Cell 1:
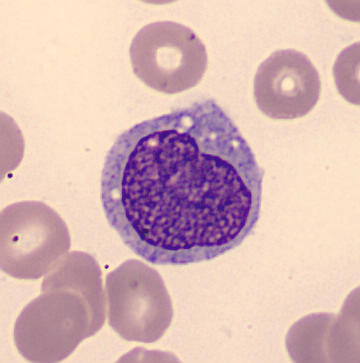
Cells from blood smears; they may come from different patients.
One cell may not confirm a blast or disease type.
Monoblast.
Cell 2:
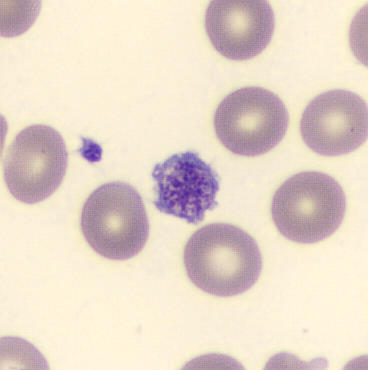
Giant platelet.
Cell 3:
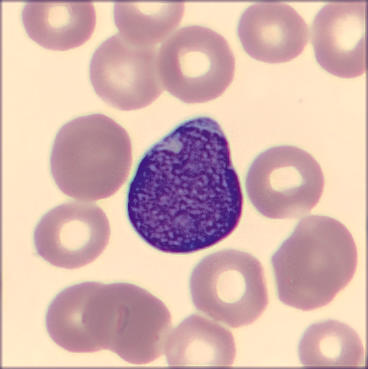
Undifferentiated blast.
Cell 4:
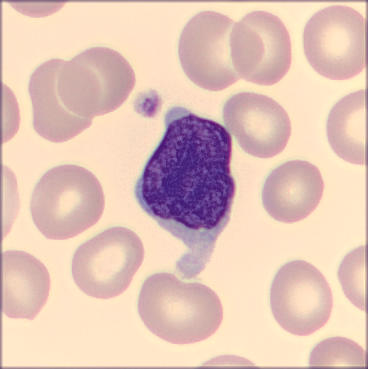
Sézary cell.